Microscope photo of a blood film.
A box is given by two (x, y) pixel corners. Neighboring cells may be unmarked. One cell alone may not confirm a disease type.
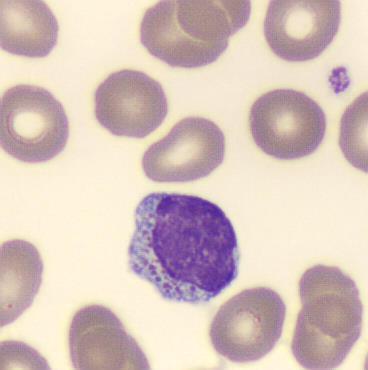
(125, 188)-(242, 306): large granular lymphocyte